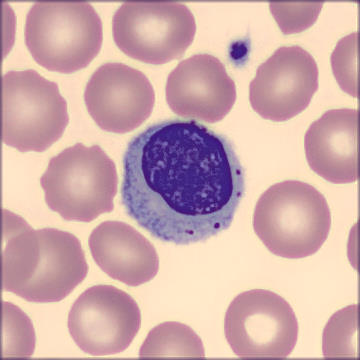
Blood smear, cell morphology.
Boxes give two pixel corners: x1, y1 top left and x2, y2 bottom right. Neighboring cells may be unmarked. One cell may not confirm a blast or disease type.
Large granular lymphocyte: x1=120 y1=118 x2=246 y2=246